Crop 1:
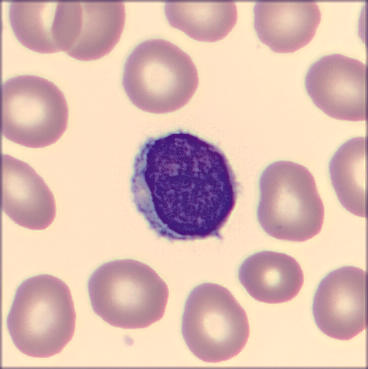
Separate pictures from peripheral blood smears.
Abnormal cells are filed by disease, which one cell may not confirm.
Lymphocyte.
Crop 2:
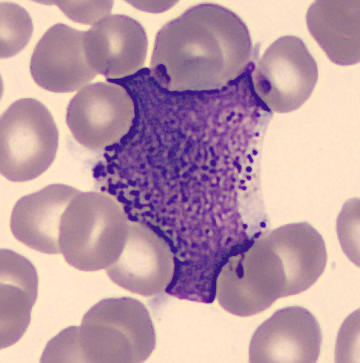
Myelocyte.
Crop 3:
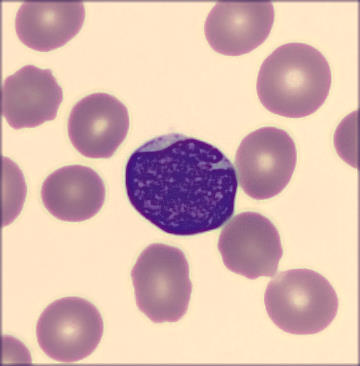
Follicular lymphoma cell.